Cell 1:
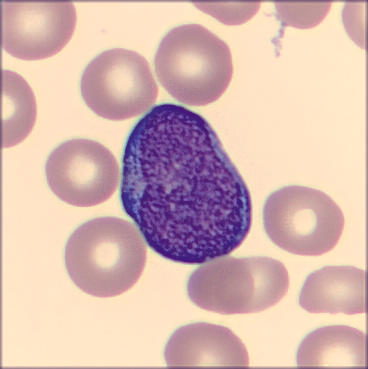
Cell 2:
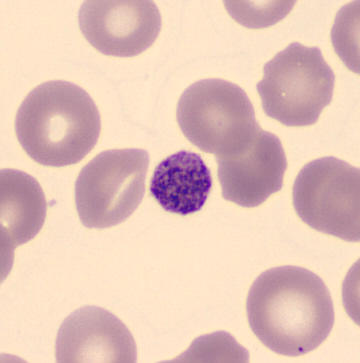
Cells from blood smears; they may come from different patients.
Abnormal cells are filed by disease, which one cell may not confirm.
Cell 1: myeloblast
Cell 2: giant platelet